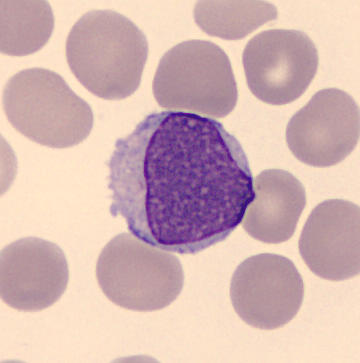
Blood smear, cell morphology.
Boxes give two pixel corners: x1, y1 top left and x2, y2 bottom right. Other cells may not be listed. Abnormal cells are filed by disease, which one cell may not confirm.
x1=106 y1=108 x2=255 y2=256: mantle cell lymphoma cell